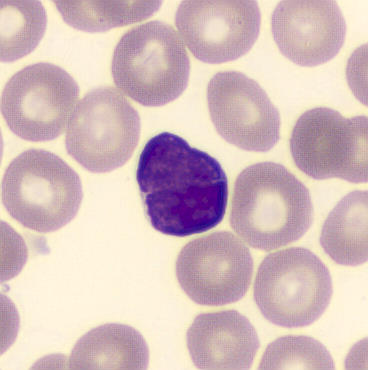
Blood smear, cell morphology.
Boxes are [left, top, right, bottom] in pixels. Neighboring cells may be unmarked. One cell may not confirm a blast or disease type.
Follicular lymphoma cell: [134, 130, 229, 238]